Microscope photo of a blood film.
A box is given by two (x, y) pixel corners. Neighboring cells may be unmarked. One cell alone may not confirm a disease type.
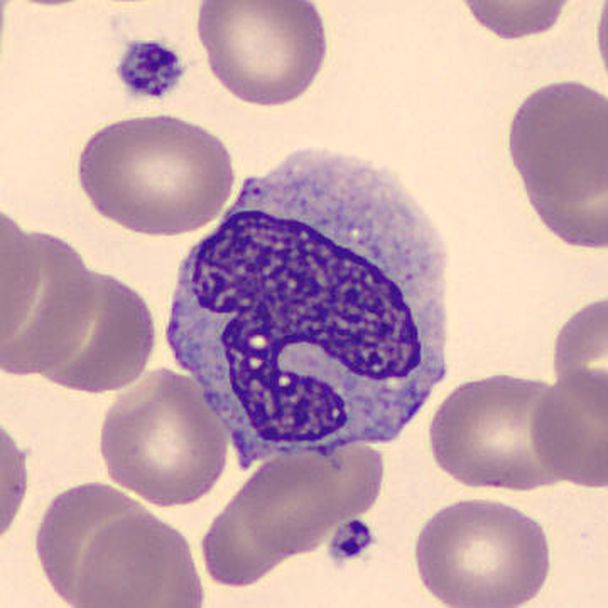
Monocyte: (165, 149)-(453, 468)